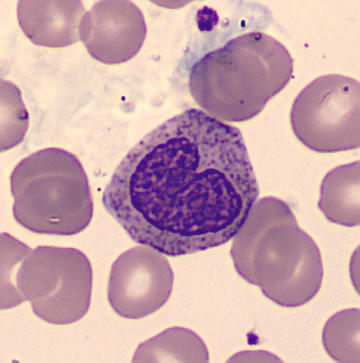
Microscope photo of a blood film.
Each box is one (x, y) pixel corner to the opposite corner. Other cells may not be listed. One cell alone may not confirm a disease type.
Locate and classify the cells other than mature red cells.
Metamyelocyte: (103, 108) to (259, 257)